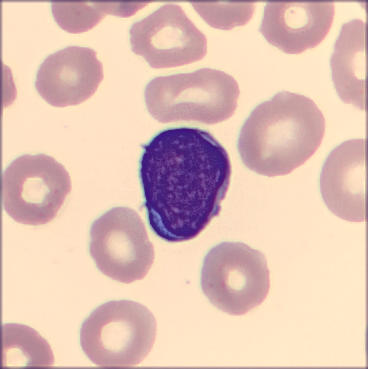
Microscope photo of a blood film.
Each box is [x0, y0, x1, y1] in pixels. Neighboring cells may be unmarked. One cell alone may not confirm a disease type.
Lymphoblast: [135, 124, 232, 242]